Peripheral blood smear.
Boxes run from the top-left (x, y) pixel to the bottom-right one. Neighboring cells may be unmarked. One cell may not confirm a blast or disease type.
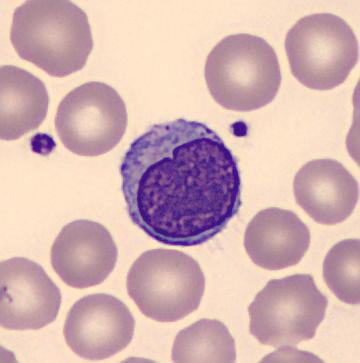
Lymphocyte: (118, 117) to (244, 247)